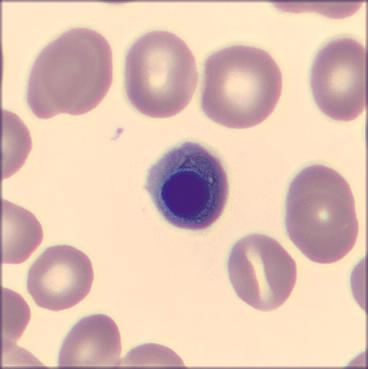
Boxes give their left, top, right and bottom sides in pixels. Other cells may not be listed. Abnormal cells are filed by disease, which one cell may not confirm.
Peripheral blood smear.
Erythroblast: left=144, top=140, right=230, bottom=231